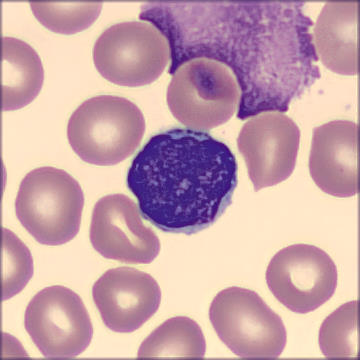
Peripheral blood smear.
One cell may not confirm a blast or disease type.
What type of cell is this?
The cell is a chronic lymphocytic leukemia cell.